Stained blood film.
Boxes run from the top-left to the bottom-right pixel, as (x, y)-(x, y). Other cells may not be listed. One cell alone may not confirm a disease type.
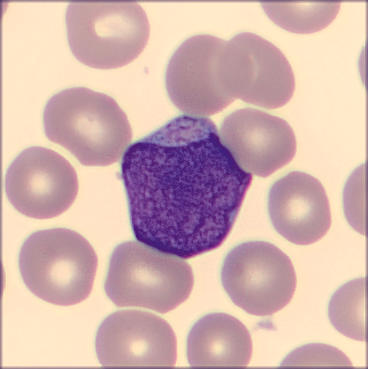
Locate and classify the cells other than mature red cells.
Myeloblast: (118, 115)-(252, 260)